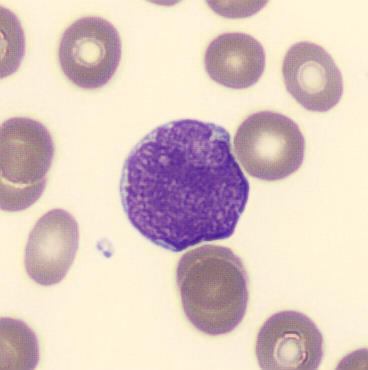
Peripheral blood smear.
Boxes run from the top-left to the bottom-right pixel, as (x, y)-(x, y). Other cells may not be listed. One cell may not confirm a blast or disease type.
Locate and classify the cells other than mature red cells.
Lymphoblast: (116, 113)-(251, 255)